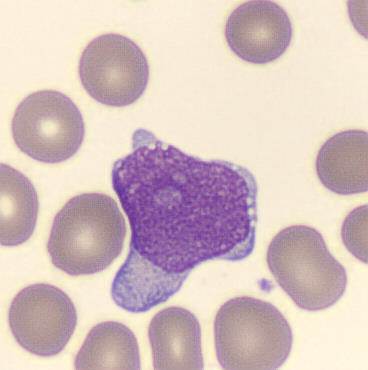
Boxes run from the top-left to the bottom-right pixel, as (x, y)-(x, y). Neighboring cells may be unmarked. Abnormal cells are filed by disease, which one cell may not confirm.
Stained blood film.
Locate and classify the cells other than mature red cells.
Undifferentiated blast: (106, 126)-(257, 313)